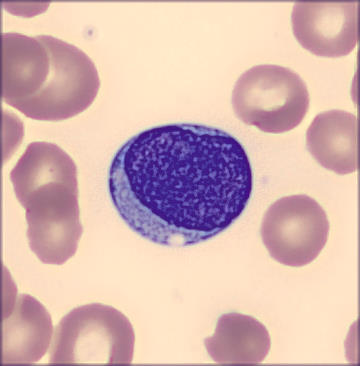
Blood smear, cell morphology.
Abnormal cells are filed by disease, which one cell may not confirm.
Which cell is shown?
Undifferentiated blast.